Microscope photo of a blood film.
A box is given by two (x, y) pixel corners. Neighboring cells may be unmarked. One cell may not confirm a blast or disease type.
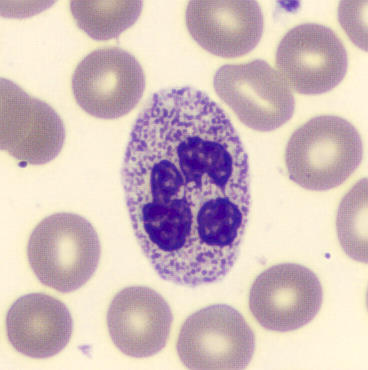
(117, 81)-(257, 291): neutrophil